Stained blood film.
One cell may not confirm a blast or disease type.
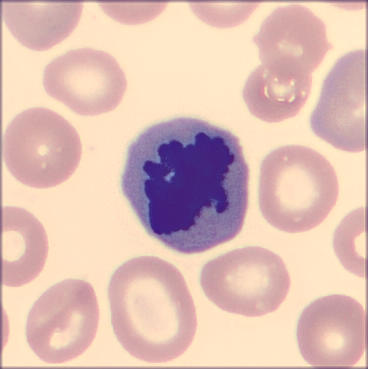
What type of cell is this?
This is an erythroblast.